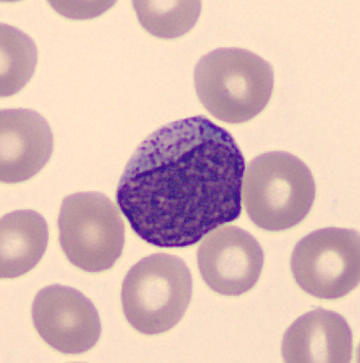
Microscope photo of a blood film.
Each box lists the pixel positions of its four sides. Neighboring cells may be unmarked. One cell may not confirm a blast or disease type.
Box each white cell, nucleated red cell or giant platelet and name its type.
Myelocyte: left=114, top=115, right=247, bottom=249